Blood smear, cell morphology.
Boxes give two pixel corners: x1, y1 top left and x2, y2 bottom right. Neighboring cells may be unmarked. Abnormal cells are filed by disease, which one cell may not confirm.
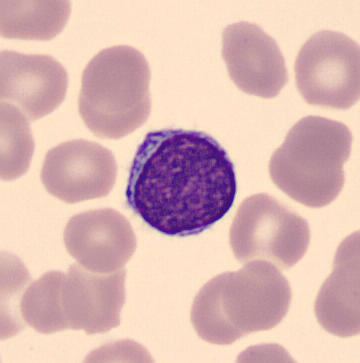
Marginal zone lymphoma cell: x1=125 y1=126 x2=237 y2=237